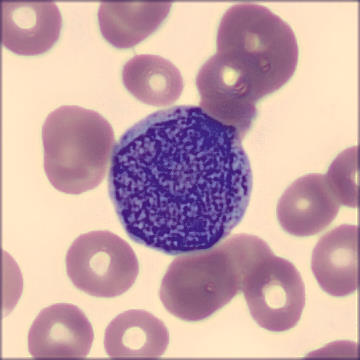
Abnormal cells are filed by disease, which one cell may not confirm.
Blood smear, cell morphology.
Acute promyelocytic leukemia (AML-M3) cell.